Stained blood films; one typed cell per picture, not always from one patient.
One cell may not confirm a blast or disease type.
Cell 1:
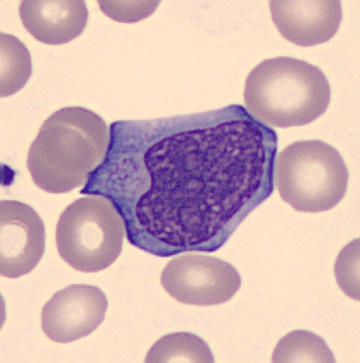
Hyperbasophilic/activated lymphocyte.
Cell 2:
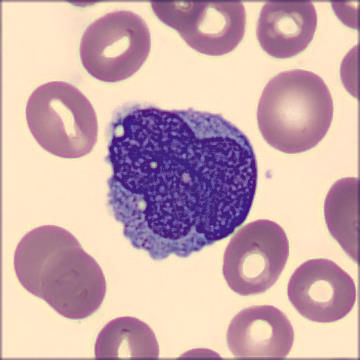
Acute promyelocytic leukemia (AML-M3) cell.